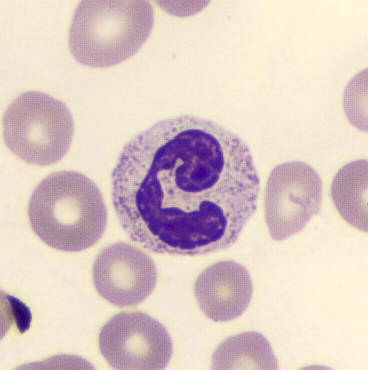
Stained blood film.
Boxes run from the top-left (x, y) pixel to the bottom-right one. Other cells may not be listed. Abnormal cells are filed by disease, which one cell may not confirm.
Neutrophil: (109, 112) to (261, 260)